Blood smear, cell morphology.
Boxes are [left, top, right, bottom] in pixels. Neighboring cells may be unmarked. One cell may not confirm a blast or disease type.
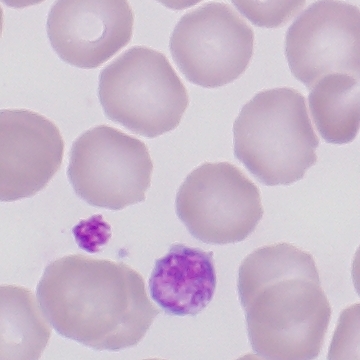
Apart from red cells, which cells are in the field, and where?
Giant platelet: [147, 242, 217, 313]